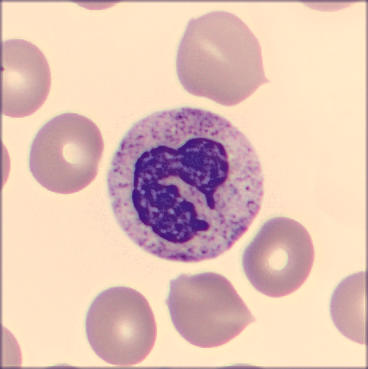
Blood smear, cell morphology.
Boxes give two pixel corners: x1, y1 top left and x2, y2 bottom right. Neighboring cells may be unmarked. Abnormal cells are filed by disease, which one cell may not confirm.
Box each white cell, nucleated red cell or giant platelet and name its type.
Neutrophil: x1=106 y1=104 x2=263 y2=263